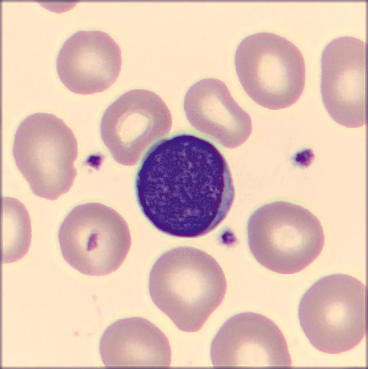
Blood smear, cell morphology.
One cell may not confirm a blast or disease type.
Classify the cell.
This is a chronic lymphocytic leukemia cell.